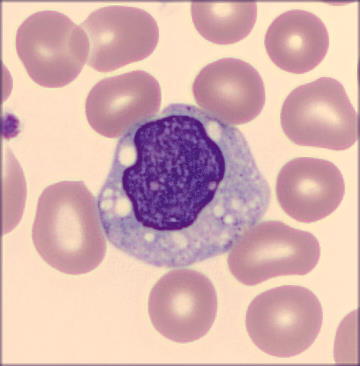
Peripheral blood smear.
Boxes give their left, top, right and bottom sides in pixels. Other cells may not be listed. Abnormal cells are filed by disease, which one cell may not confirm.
left=93, top=101, right=269, bottom=269: monocyte